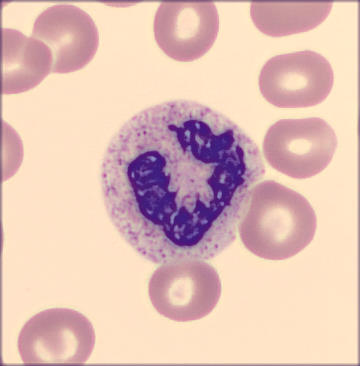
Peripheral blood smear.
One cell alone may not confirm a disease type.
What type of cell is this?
Neutrophil.